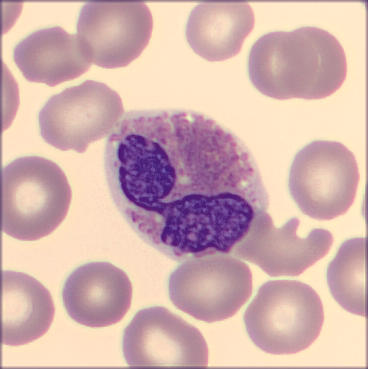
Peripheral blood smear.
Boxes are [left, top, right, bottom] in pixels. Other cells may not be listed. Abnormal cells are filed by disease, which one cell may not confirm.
Eosinophil: [103, 105, 268, 260]